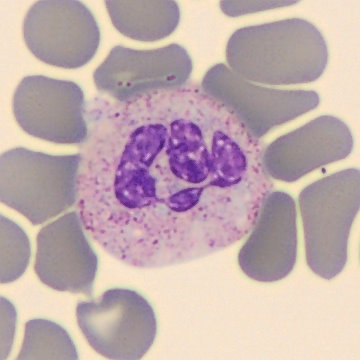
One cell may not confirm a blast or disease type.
Microscope photo of a blood film.
Cell type: neutrophil.